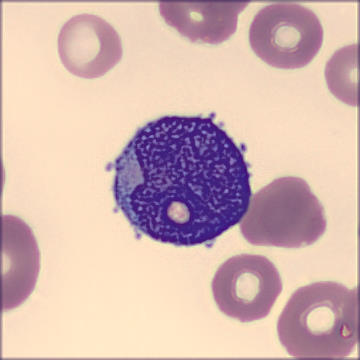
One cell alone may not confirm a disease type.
Microscope photo of a blood film.
The cell is an undifferentiated blast.